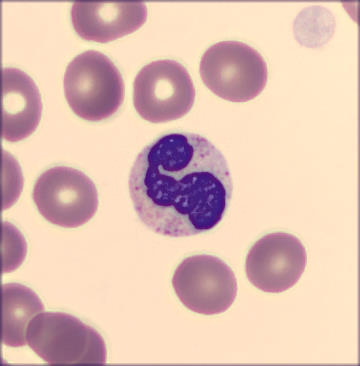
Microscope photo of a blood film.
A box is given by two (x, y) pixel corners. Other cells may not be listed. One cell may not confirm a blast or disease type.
Neutrophil: (127, 131)-(232, 238)